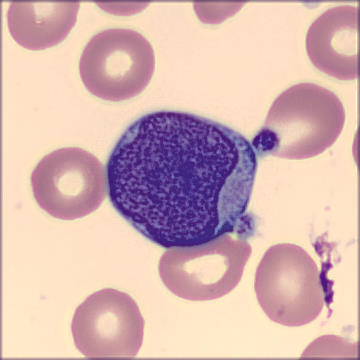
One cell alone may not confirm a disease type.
Peripheral blood smear.
The cell is a myeloblast.